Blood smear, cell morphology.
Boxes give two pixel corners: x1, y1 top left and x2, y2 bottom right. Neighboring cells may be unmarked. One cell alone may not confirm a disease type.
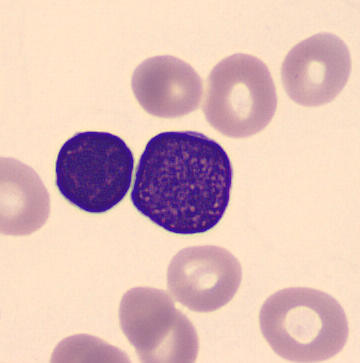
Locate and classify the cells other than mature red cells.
Lymphoblast: x1=52 y1=129 x2=135 y2=212
Lymphoblast: x1=130 y1=129 x2=235 y2=236